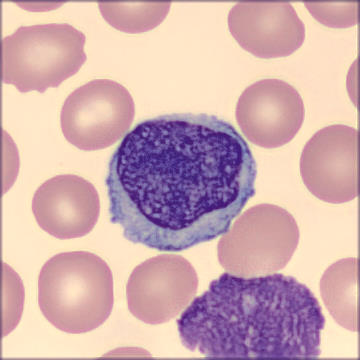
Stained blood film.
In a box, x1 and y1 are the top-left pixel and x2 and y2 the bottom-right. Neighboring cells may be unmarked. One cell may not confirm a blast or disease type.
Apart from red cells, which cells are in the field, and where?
Chronic lymphocytic leukemia cell: x1=104 y1=111 x2=258 y2=253
Lysed cell: x1=161 y1=265 x2=320 y2=338